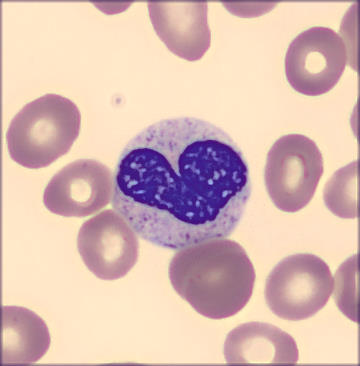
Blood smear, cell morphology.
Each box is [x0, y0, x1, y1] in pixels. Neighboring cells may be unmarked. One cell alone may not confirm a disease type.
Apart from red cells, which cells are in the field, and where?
Metamyelocyte: [111, 114, 253, 251]